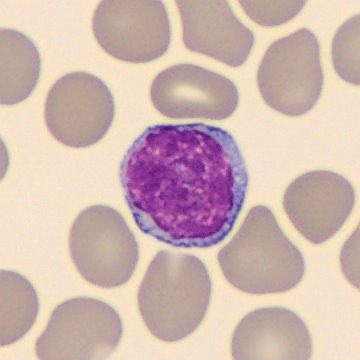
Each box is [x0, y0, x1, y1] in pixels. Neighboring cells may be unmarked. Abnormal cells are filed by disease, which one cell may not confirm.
Blood smear, cell morphology.
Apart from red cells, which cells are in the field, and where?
Chronic lymphocytic leukemia cell: [117, 118, 253, 252]